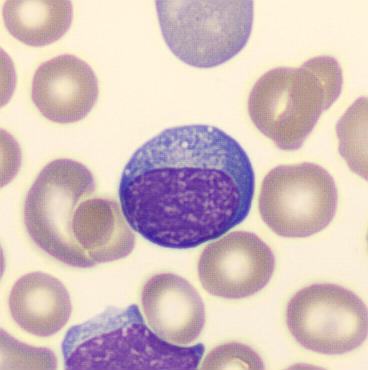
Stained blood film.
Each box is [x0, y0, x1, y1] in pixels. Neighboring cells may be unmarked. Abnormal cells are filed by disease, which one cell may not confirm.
Hyperbasophilic/activated lymphocyte: [115, 119, 259, 251]